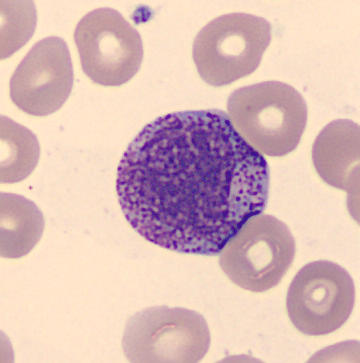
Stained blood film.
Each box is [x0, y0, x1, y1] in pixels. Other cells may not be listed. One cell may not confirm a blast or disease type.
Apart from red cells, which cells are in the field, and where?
Myelocyte: [113, 105, 270, 256]